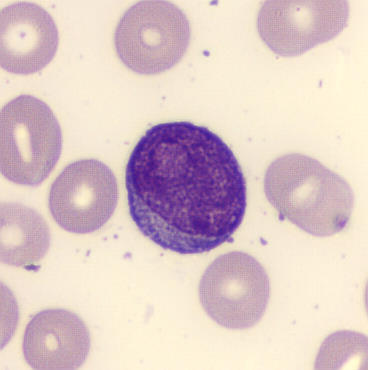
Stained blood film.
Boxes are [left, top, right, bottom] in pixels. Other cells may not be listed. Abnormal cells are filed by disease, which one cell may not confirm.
Lymphoblast: [123, 118, 249, 257]